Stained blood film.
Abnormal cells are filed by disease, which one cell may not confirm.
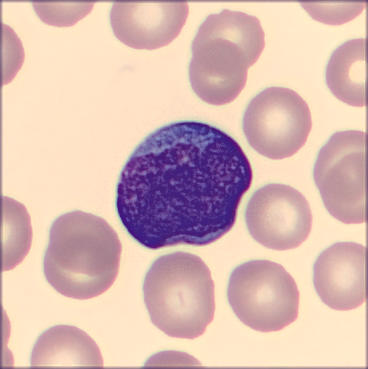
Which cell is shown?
Lymphoblast.